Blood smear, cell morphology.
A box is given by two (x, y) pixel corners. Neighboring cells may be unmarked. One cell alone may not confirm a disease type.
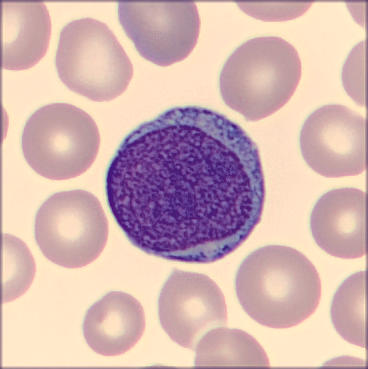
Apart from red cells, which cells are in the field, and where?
Hyperbasophilic/activated lymphocyte: (105, 103)-(266, 263)